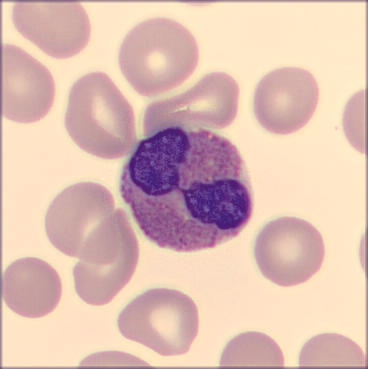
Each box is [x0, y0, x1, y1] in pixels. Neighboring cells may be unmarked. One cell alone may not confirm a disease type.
Microscope photo of a blood film.
Eosinophil: [118, 121, 255, 254]